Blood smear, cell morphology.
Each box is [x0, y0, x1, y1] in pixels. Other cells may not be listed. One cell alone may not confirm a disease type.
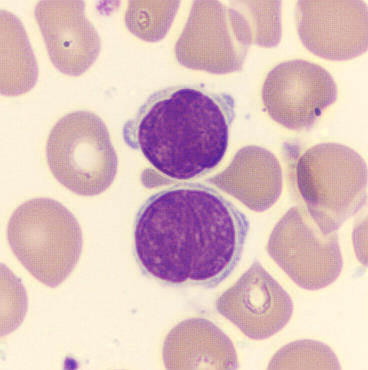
[125, 82, 232, 186]: Sézary cell
[130, 180, 247, 288]: Sézary cell